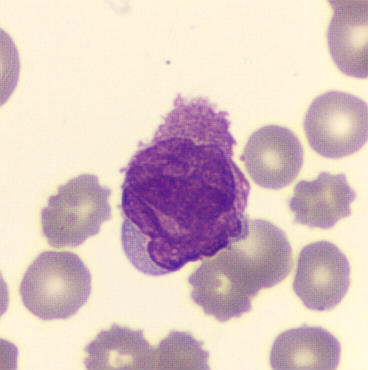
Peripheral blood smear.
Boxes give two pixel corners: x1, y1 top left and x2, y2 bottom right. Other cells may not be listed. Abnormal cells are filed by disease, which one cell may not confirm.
Acute promyelocytic leukemia (AML-M3) cell: x1=116 y1=99 x2=253 y2=275